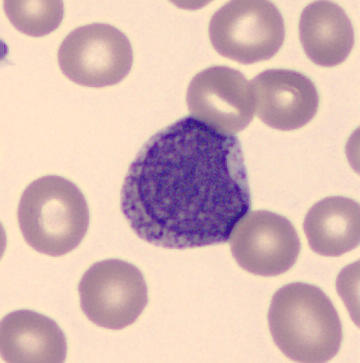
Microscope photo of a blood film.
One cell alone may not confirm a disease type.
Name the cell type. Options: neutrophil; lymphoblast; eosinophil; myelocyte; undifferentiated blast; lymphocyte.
Myelocyte.